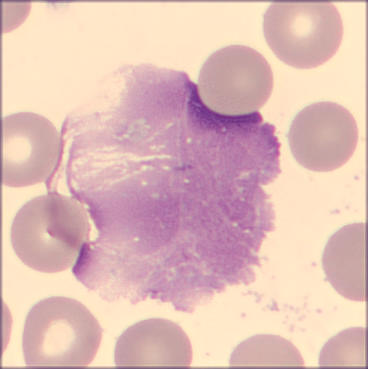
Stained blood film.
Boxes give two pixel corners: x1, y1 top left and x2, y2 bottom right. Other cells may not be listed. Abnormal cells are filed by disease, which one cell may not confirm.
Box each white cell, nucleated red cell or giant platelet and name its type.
Lysed cell: x1=65 y1=64 x2=277 y2=315